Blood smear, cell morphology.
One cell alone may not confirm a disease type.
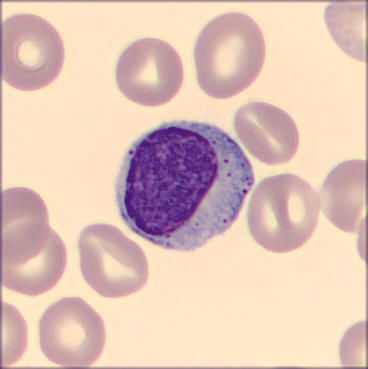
This is a large granular lymphocyte.